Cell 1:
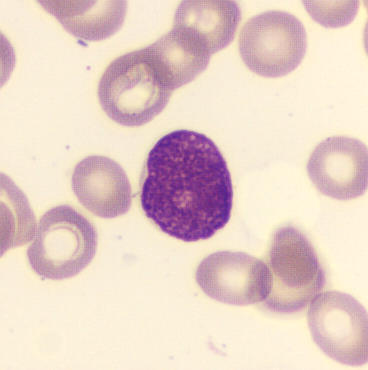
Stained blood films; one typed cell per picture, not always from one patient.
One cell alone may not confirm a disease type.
Lymphoblast.
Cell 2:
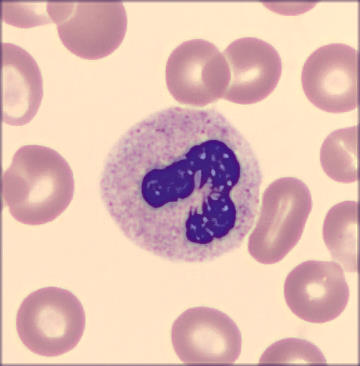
Neutrophil.